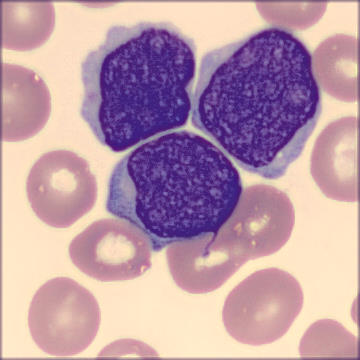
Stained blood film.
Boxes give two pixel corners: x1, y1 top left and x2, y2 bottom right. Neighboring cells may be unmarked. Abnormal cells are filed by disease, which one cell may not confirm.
3 cells are marked: undifferentiated blast (3).
Undifferentiated blast: x1=80 y1=18 x2=197 y2=152
Undifferentiated blast: x1=104 y1=130 x2=244 y2=250
Undifferentiated blast: x1=193 y1=26 x2=324 y2=178